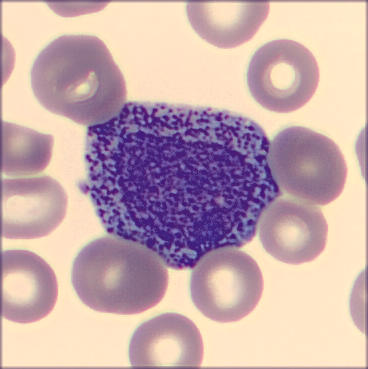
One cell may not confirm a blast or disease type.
Blood smear, cell morphology.
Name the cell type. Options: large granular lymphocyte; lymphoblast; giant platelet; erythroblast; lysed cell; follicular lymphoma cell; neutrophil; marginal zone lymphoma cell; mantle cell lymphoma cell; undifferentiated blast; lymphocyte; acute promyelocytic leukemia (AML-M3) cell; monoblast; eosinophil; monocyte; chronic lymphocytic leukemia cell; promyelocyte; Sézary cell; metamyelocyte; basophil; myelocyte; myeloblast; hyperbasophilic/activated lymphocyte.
Promyelocyte.